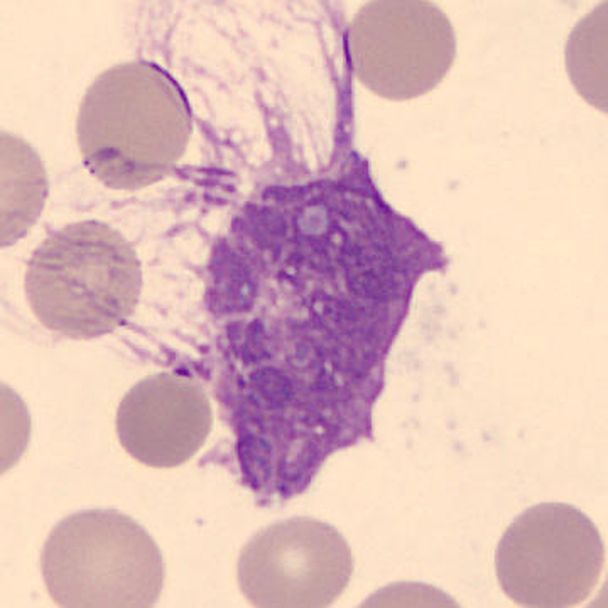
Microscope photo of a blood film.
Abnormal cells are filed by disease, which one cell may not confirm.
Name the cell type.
Lysed cell.